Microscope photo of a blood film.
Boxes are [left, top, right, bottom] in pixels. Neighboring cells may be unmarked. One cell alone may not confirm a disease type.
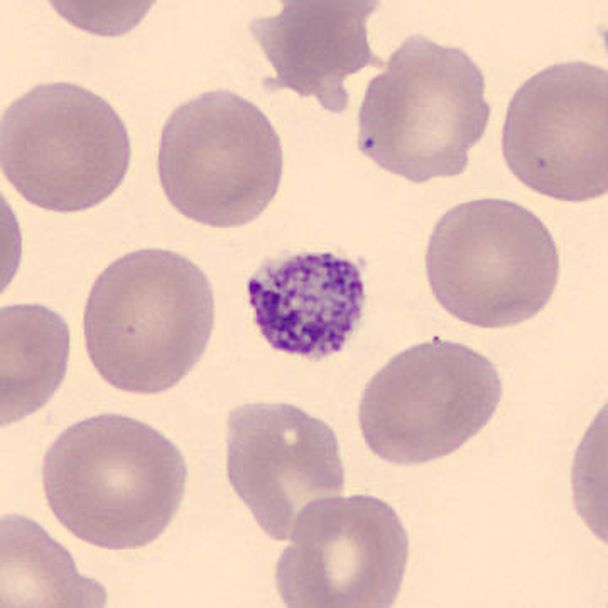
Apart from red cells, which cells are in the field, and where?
Giant platelet: [247, 249, 367, 362]